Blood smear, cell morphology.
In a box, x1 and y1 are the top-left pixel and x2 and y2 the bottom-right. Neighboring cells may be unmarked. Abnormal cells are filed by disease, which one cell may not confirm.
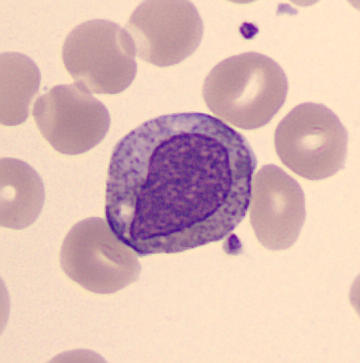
Myelocyte: x1=104 y1=111 x2=256 y2=256